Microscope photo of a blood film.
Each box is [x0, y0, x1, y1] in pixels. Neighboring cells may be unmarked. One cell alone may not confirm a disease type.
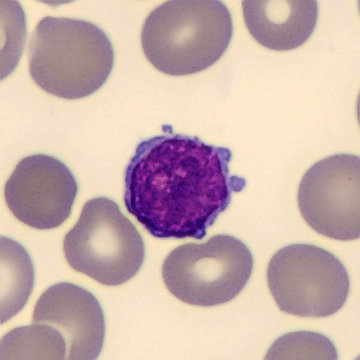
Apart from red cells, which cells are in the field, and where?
Lymphocyte: [122, 128, 233, 242]